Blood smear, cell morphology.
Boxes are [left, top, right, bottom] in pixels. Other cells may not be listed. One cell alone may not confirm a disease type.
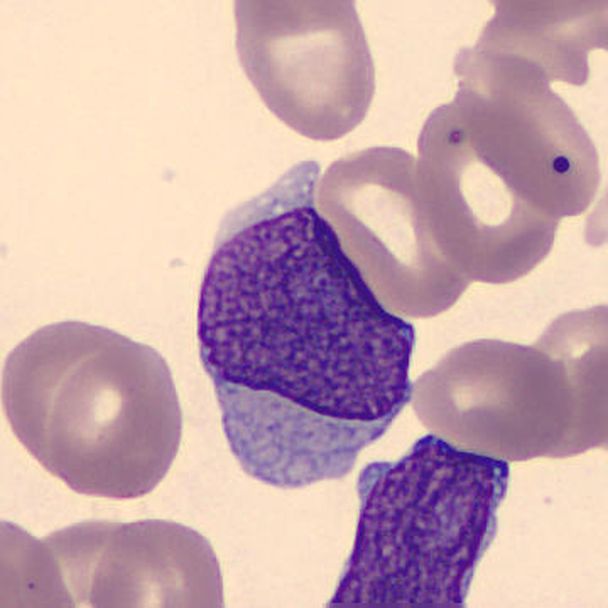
Myeloblast: [191, 160, 415, 493]